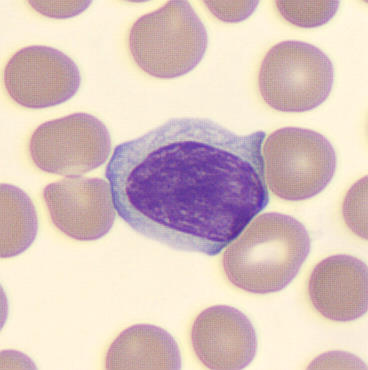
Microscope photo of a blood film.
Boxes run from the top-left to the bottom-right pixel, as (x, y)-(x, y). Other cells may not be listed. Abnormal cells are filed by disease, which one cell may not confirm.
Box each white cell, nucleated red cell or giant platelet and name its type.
Chronic lymphocytic leukemia cell: (104, 114)-(271, 259)